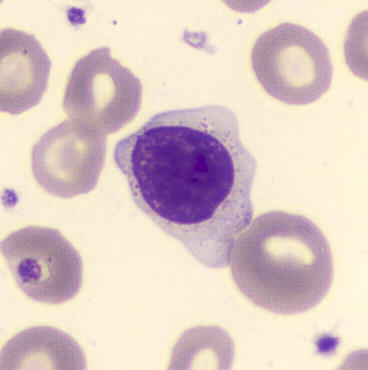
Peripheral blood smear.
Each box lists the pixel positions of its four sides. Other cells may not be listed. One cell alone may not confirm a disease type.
left=117, top=98, right=258, bottom=264: large granular lymphocyte